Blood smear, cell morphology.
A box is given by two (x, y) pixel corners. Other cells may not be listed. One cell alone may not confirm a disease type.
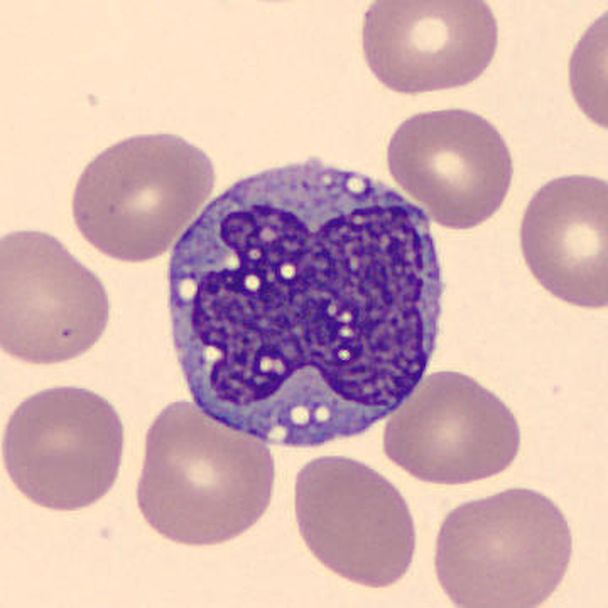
(163, 158)-(450, 452): monoblast